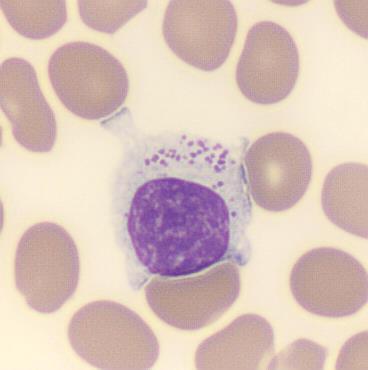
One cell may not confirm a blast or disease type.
Microscope photo of a blood film.
The cell is a large granular lymphocyte.